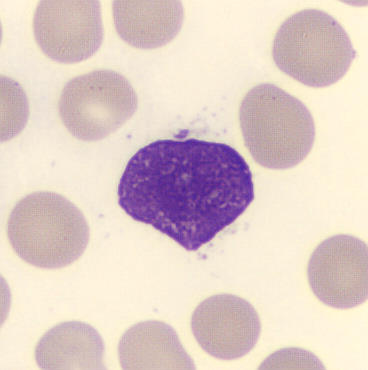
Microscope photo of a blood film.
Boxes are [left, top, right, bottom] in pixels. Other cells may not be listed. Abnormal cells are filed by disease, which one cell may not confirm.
Lysed cell: [115, 133, 257, 252]